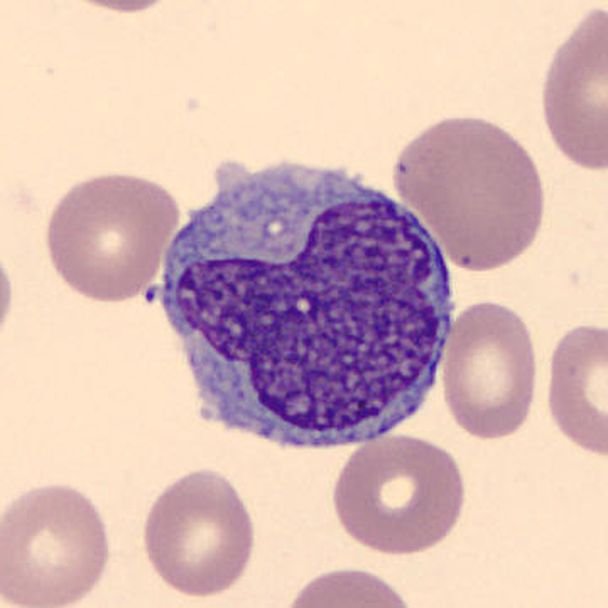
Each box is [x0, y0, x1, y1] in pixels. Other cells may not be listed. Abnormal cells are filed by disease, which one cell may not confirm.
Blood smear, cell morphology.
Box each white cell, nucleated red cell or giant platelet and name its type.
Monoblast: [159, 160, 456, 452]